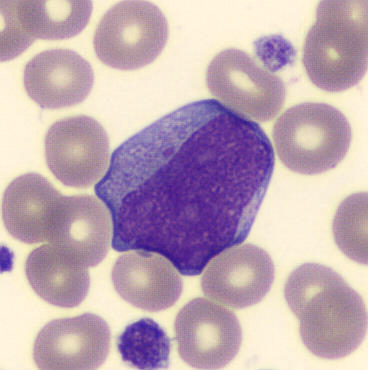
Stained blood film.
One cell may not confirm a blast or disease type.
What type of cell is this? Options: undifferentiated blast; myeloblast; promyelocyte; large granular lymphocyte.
This is a myeloblast.